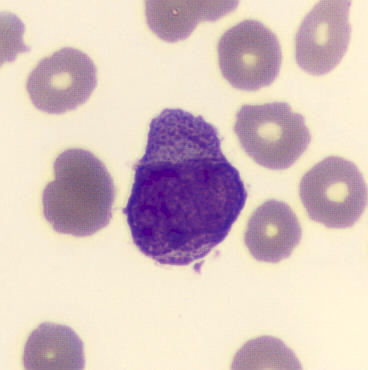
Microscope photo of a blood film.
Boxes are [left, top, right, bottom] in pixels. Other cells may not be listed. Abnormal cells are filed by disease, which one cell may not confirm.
Acute promyelocytic leukemia (AML-M3) cell: [123, 107, 249, 269]